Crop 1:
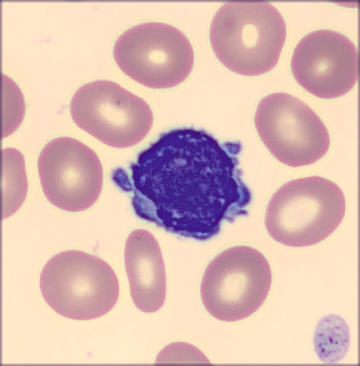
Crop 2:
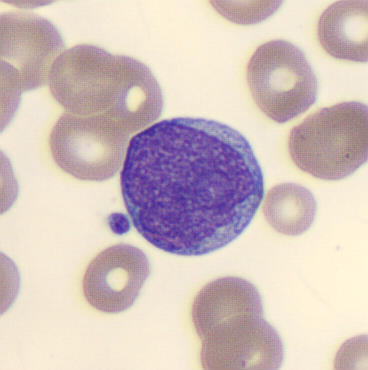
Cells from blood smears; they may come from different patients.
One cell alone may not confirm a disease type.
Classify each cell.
Crop 1: lymphocyte
Crop 2: myeloblast